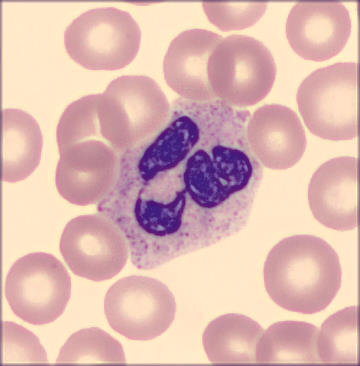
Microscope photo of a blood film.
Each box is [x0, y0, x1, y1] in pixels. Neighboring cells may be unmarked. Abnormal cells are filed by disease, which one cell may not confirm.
Neutrophil: [100, 96, 265, 270]